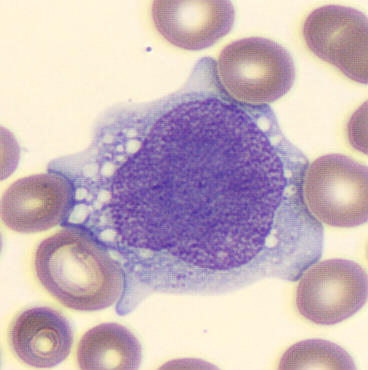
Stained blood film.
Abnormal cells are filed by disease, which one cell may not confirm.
Monoblast.